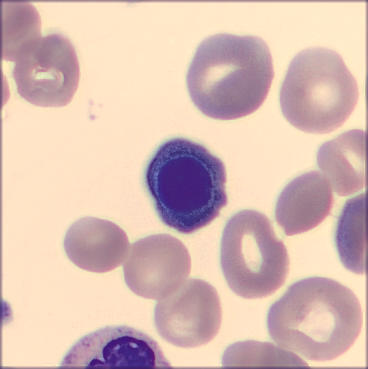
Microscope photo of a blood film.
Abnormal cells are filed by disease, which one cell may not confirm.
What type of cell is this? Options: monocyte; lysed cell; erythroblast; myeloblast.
The cell is an erythroblast.